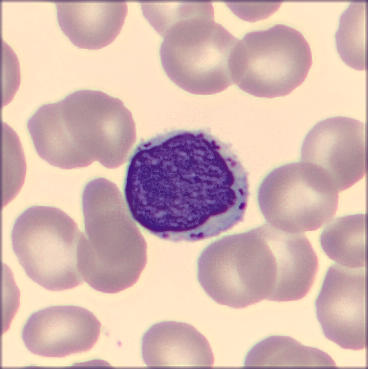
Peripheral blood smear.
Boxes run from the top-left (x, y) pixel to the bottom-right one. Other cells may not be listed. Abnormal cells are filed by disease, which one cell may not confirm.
Large granular lymphocyte: (123, 126) to (250, 243)